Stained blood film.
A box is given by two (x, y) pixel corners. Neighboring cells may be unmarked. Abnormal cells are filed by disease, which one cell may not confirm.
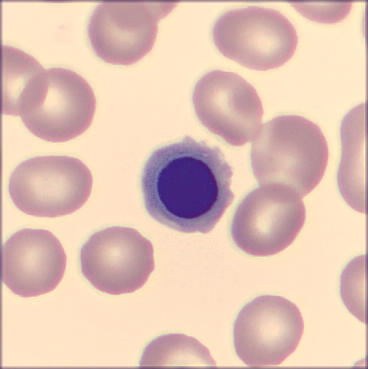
(140, 136)-(233, 235): erythroblast